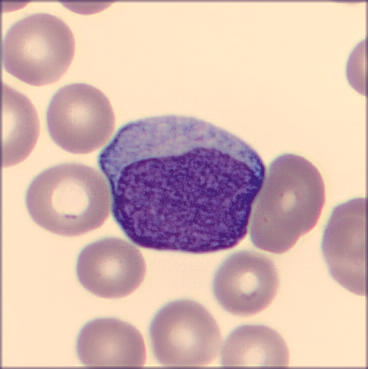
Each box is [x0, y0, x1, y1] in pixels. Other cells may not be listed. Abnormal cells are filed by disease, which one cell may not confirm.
Stained blood film.
Myeloblast: [96, 112, 265, 258]